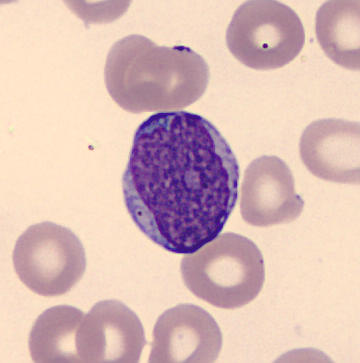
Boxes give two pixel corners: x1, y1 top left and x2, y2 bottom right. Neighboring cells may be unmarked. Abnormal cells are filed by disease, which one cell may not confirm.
Microscope photo of a blood film.
Lymphoblast: x1=121 y1=110 x2=241 y2=256